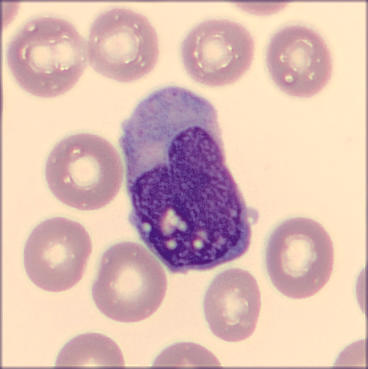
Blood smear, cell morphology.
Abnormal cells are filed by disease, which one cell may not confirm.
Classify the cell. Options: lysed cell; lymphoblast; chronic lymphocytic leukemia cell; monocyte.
This is a monocyte.